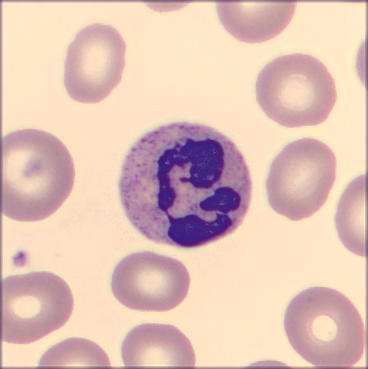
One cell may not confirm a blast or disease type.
Stained blood film.
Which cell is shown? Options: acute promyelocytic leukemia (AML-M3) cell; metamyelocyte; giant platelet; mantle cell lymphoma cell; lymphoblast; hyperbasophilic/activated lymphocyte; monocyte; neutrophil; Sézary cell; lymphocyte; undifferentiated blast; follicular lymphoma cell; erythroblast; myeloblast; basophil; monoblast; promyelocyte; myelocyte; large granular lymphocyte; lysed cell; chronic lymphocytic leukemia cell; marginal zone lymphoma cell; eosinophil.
Neutrophil.